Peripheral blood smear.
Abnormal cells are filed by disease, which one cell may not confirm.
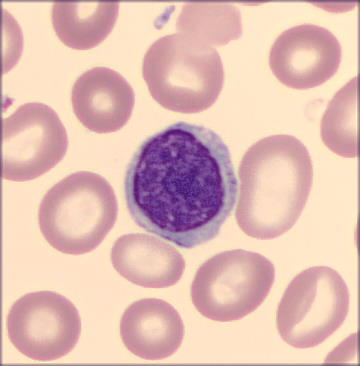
Classified as a chronic lymphocytic leukemia cell.